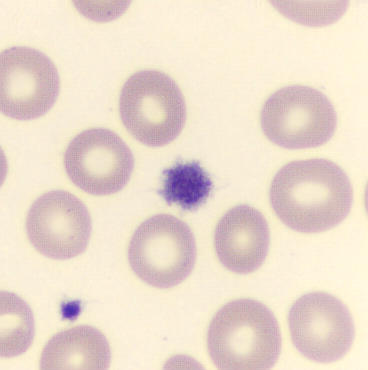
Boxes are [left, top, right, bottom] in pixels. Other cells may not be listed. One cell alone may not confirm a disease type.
Peripheral blood smear.
Giant platelet: [152, 149, 213, 214]